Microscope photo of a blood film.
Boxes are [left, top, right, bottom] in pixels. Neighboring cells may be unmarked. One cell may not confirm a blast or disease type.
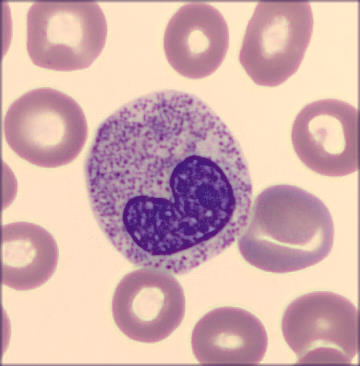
Neutrophil: [83, 86, 251, 277]